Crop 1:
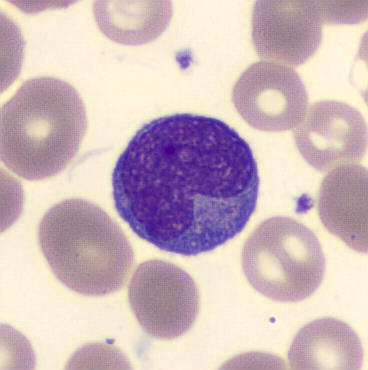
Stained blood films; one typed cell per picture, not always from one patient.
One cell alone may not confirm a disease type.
Hyperbasophilic/activated lymphocyte.
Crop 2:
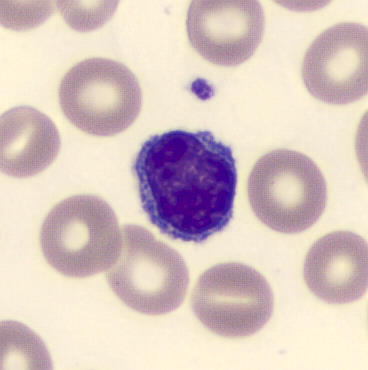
Lymphocyte.